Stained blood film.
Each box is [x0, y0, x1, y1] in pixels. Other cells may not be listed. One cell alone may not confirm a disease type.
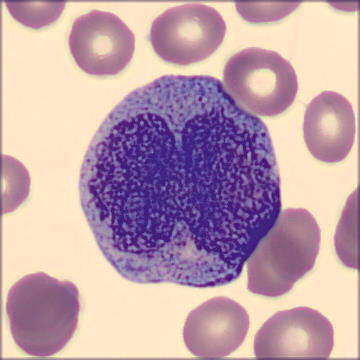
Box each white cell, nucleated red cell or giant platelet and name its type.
Acute promyelocytic leukemia (AML-M3) cell: [79, 70, 280, 288]